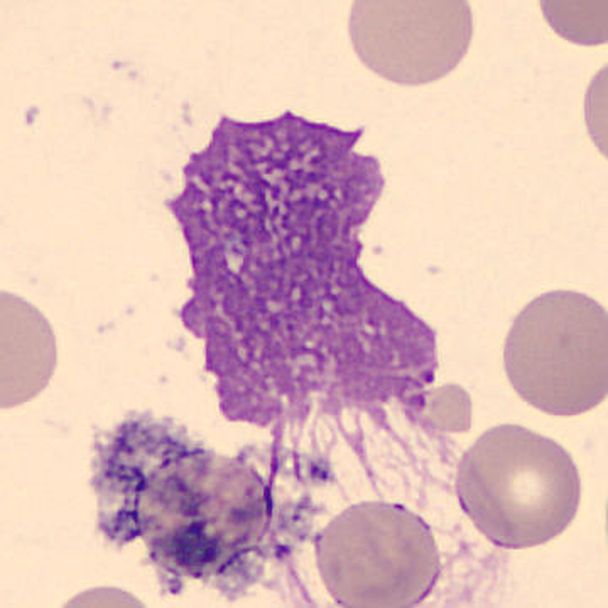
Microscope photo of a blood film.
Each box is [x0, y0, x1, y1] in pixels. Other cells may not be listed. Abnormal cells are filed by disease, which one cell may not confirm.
Lysed cell: [165, 90, 434, 459]